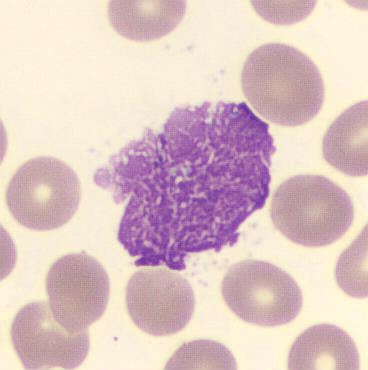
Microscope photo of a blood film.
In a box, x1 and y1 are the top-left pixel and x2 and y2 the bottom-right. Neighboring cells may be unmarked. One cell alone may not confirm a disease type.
Lysed cell: x1=101 y1=97 x2=278 y2=274